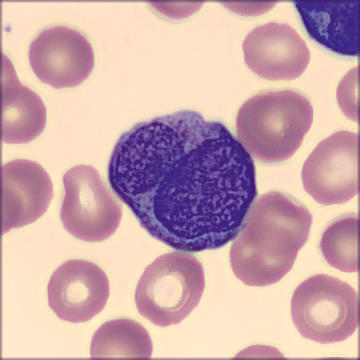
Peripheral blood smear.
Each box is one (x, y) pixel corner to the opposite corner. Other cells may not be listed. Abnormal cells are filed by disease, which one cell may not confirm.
Acute promyelocytic leukemia (AML-M3) cell: (106, 107) to (259, 253)